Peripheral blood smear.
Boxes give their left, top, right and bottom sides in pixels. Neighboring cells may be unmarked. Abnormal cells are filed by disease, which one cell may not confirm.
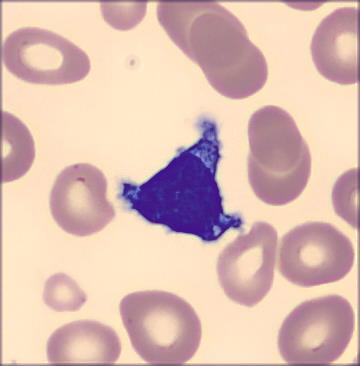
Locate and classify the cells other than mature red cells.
Lymphocyte: left=117, top=118, right=228, bottom=244